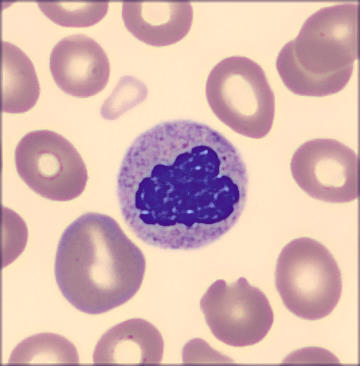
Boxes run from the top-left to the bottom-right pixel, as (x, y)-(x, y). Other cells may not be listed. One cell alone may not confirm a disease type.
Stained blood film.
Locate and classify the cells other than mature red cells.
Neutrophil: (114, 117)-(251, 254)